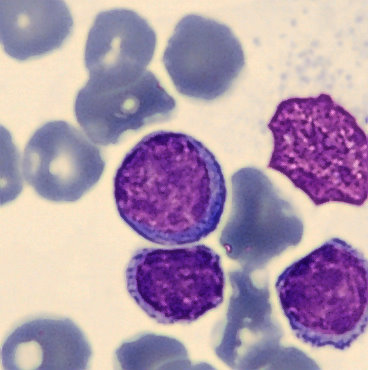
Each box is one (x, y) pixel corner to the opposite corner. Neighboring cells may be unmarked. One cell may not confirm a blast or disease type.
Blood smear, cell morphology.
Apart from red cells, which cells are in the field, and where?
4 cells are marked: chronic lymphocytic leukemia cell (4).
Chronic lymphocytic leukemia cell: (110, 128) to (228, 246)
Chronic lymphocytic leukemia cell: (124, 244) to (226, 325)
Chronic lymphocytic leukemia cell: (266, 89) to (368, 208)
Chronic lymphocytic leukemia cell: (273, 236) to (368, 351)